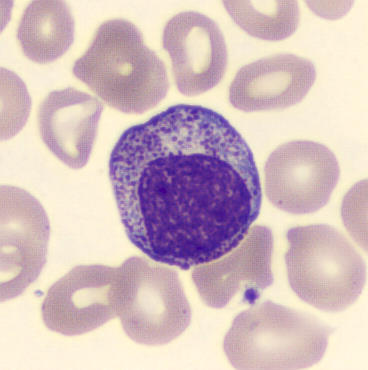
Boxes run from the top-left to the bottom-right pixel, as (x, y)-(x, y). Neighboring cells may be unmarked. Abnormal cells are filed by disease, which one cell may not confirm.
Peripheral blood smear.
Promyelocyte: (105, 102)-(264, 271)